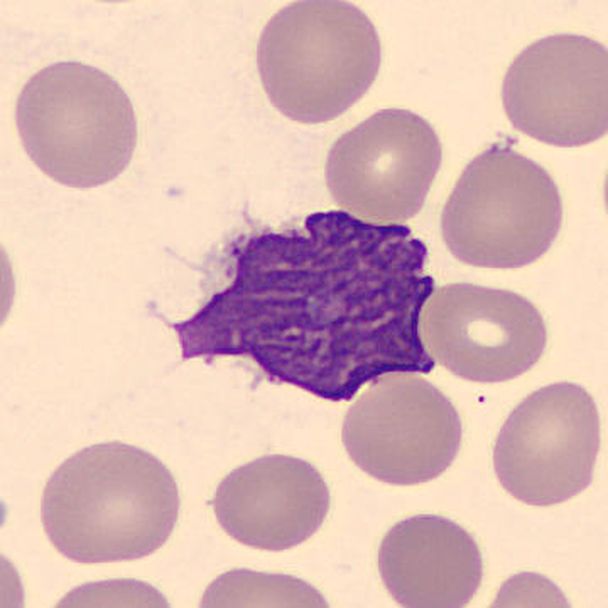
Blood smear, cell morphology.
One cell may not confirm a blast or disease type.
Lysed cell.